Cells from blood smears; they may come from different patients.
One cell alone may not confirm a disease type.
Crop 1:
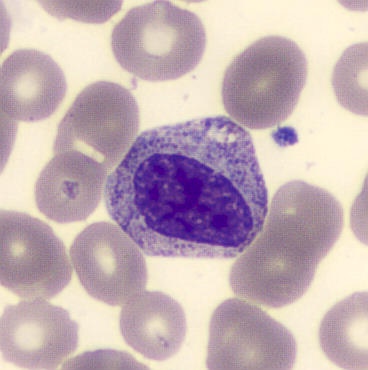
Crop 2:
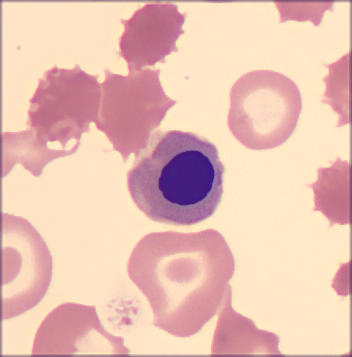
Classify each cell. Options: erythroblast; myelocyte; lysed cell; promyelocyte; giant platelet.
Crop 1: myelocyte
Crop 2: erythroblast